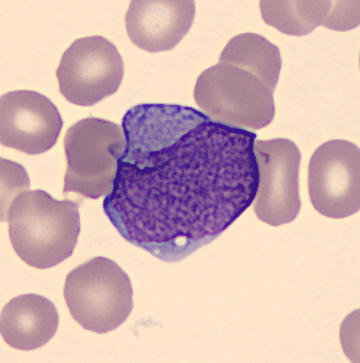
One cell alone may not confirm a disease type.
Stained blood film.
This is a myeloblast.